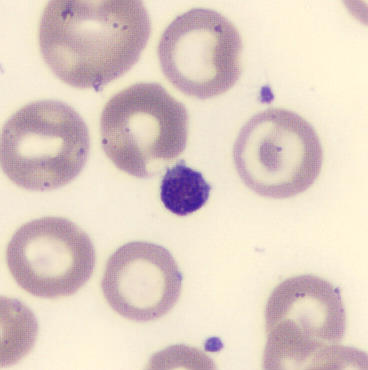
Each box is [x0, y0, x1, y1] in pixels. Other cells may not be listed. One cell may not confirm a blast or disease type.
Stained blood film.
Giant platelet: [141, 147, 216, 217]